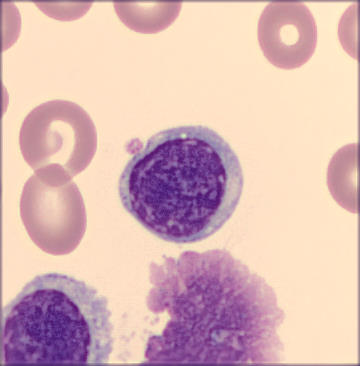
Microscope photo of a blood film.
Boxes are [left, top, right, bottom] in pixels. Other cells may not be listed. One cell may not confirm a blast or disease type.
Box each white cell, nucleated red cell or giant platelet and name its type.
3 cells are marked: chronic lymphocytic leukemia cell (2) and lysed cell (1).
Chronic lymphocytic leukemia cell: [0, 269, 114, 366]
Chronic lymphocytic leukemia cell: [118, 123, 245, 247]
Lysed cell: [133, 263, 287, 366]